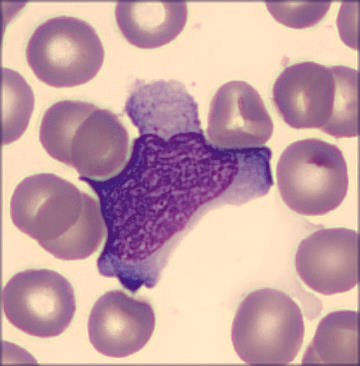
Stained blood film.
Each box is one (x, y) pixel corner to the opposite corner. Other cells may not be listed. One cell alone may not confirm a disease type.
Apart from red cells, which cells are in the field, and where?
Hyperbasophilic/activated lymphocyte: (83, 82) to (270, 294)